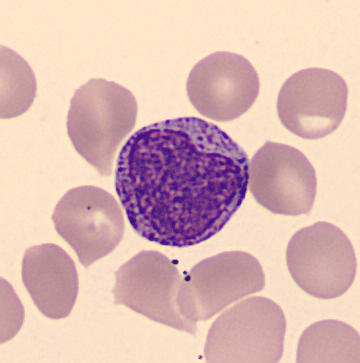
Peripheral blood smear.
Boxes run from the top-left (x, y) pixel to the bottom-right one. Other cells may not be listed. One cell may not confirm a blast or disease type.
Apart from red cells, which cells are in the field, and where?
Myelocyte: (113, 113) to (252, 251)